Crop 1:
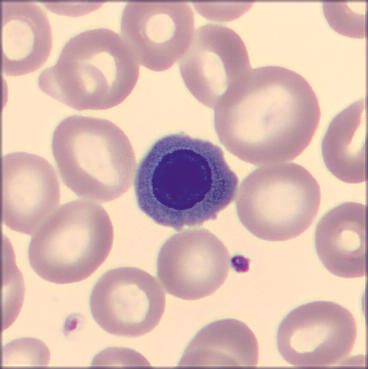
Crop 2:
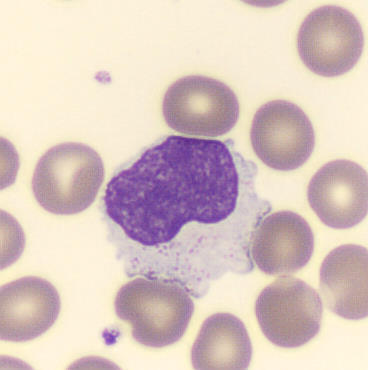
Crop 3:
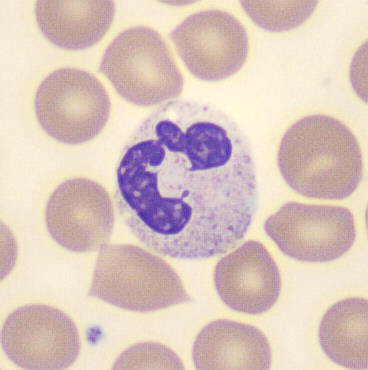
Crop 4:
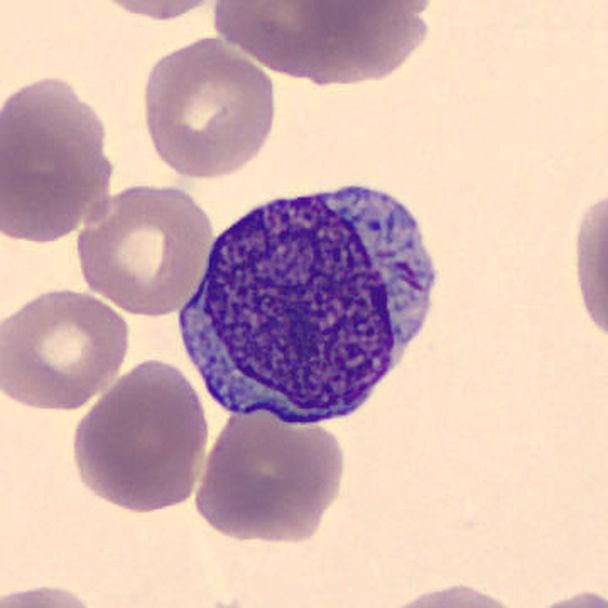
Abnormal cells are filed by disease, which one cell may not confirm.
Separate pictures from peripheral blood smears.
Crop 1: erythroblast
Crop 2: large granular lymphocyte
Crop 3: neutrophil
Crop 4: myeloblast